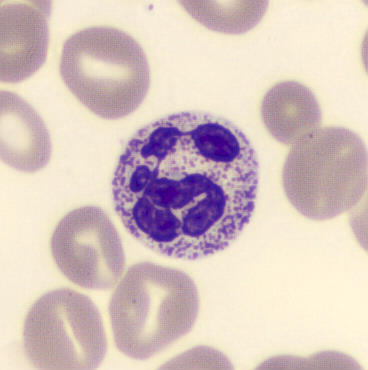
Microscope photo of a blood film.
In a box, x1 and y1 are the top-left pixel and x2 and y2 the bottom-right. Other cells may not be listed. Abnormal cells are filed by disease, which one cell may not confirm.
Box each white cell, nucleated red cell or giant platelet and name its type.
Neutrophil: x1=110 y1=105 x2=261 y2=261